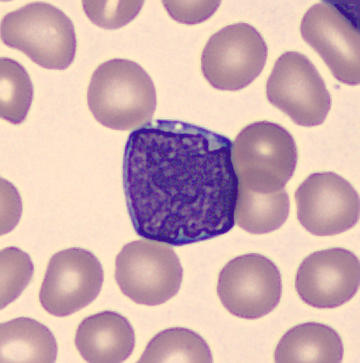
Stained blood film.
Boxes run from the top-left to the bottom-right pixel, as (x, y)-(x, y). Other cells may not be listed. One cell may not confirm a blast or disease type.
Lymphoblast: (119, 114)-(242, 246)